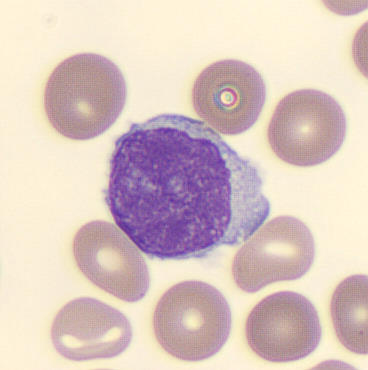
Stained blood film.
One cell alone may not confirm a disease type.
Classified as a mantle cell lymphoma cell.